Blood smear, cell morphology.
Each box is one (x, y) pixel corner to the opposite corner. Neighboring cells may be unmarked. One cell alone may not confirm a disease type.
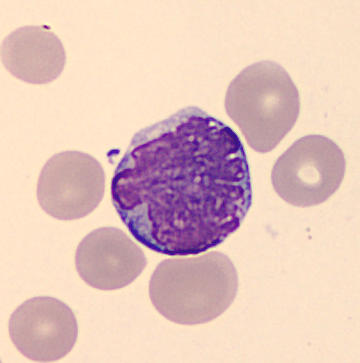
Lymphoblast: (109, 103) to (253, 256)